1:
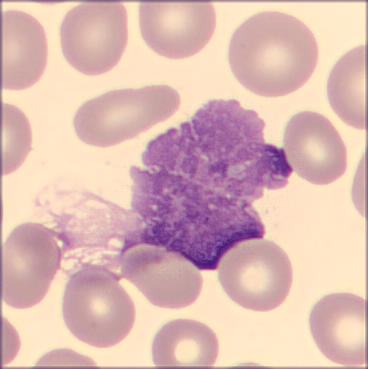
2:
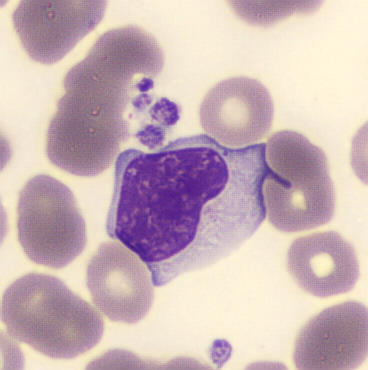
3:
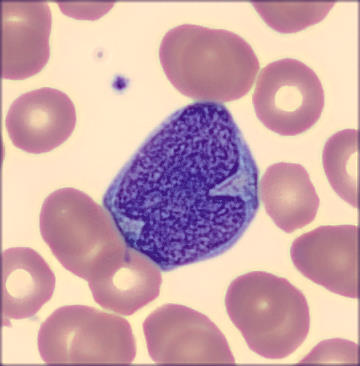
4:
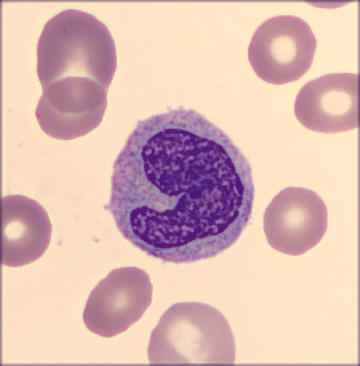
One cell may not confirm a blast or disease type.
Stained blood films; one typed cell per picture, not always from one patient.
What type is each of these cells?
1: lysed cell
2: hyperbasophilic/activated lymphocyte
3: myeloblast
4: monocyte